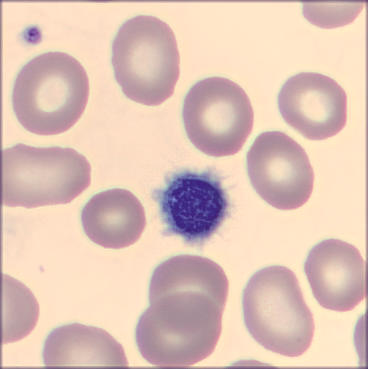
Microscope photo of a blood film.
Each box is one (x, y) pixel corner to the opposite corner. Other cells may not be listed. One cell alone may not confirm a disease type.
(153, 166) to (231, 246): giant platelet